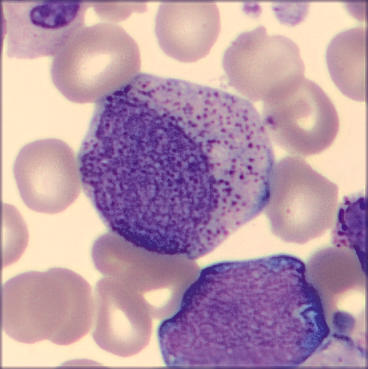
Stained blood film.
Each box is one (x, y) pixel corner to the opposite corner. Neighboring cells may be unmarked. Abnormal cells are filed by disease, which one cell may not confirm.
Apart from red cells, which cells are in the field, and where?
Myelocyte: (76, 70) to (274, 262)
Undifferentiated blast: (155, 252) to (333, 367)